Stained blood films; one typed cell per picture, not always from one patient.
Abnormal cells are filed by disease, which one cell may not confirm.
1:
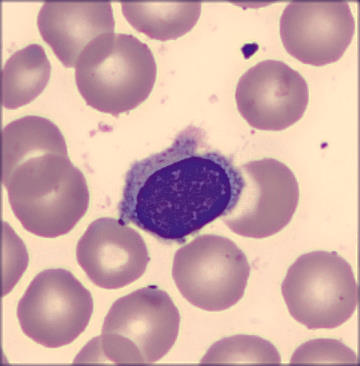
Large granular lymphocyte.
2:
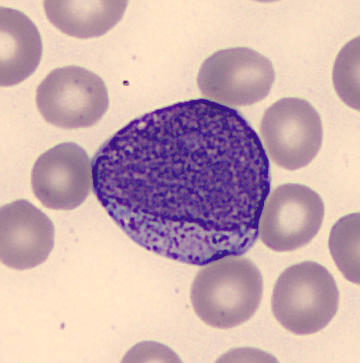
Promyelocyte.
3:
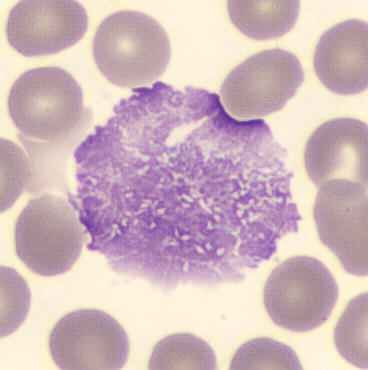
Lysed cell.